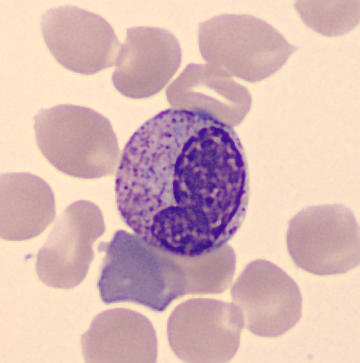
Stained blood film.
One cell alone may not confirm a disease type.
Metamyelocyte.